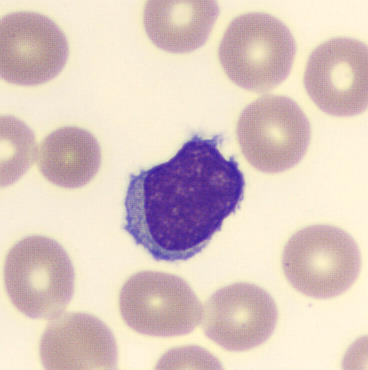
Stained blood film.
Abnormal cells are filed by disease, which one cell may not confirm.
Marginal zone lymphoma cell.